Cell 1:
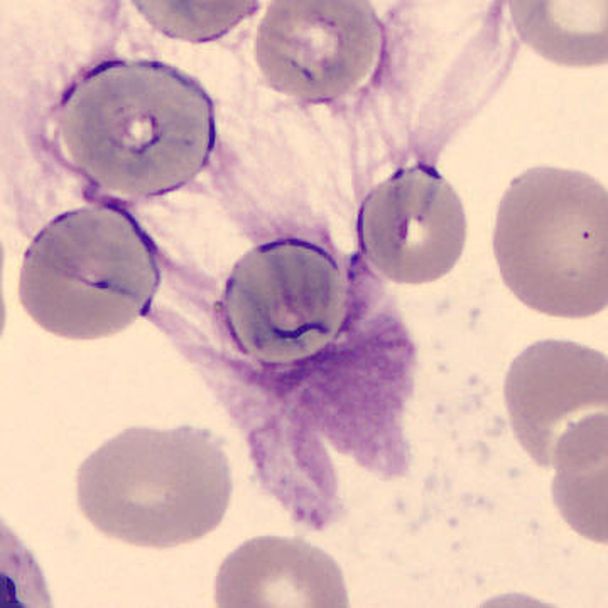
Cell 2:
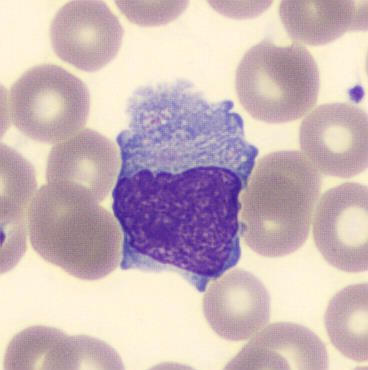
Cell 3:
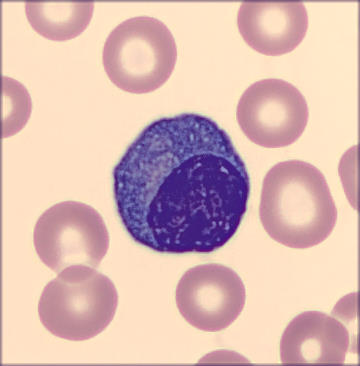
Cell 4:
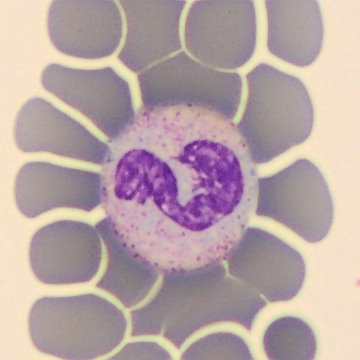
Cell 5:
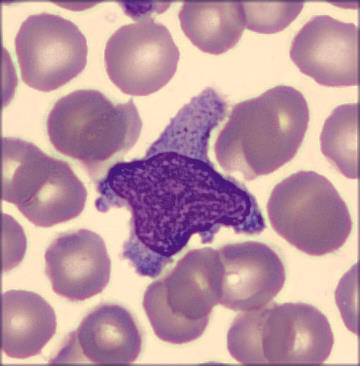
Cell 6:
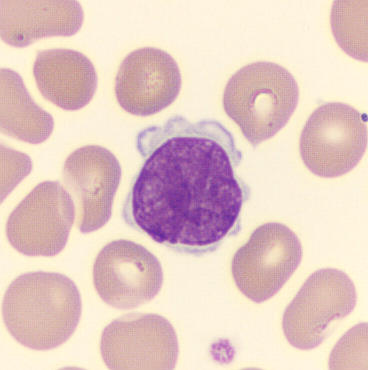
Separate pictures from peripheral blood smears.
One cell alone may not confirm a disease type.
Cell 1: lysed cell
Cell 2: hyperbasophilic/activated lymphocyte
Cell 3: hyperbasophilic/activated lymphocyte
Cell 4: neutrophil
Cell 5: large granular lymphocyte
Cell 6: Sézary cell